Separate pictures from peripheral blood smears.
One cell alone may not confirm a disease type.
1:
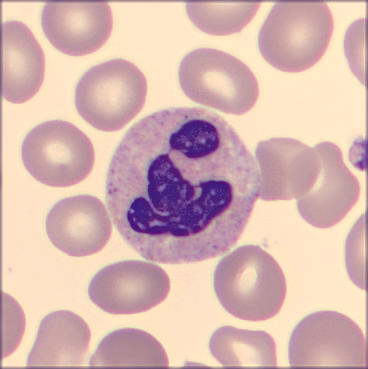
Neutrophil.
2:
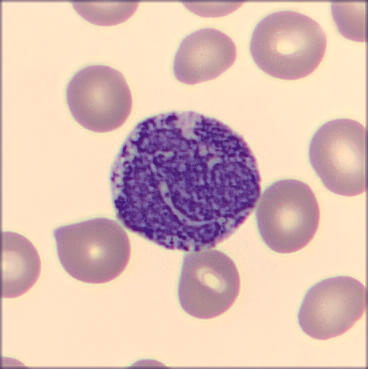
Basophil.
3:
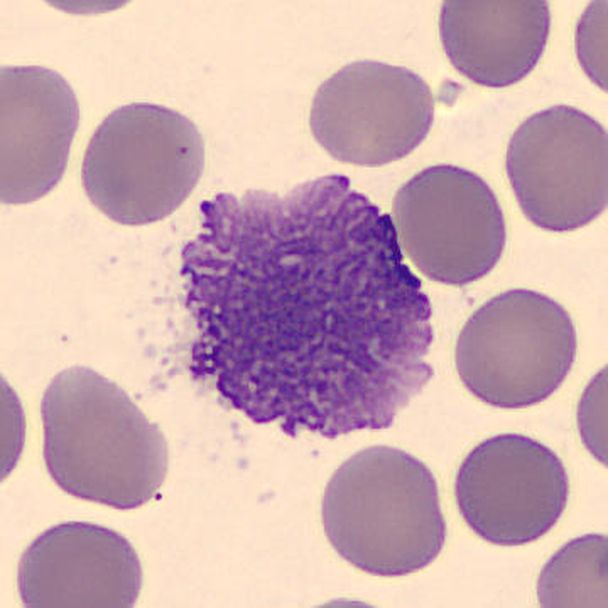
Lysed cell.